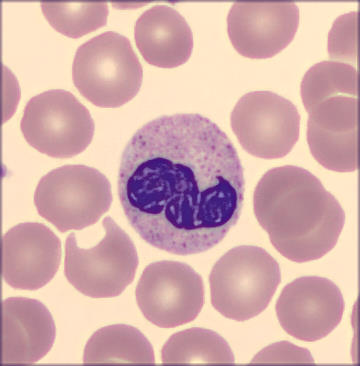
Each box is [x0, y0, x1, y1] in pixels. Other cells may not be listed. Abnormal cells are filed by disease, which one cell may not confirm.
Microscope photo of a blood film.
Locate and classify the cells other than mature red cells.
Neutrophil: [117, 112, 247, 258]